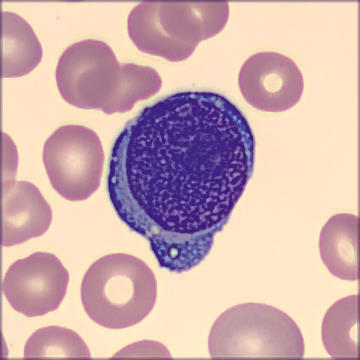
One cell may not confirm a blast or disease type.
Microscope photo of a blood film.
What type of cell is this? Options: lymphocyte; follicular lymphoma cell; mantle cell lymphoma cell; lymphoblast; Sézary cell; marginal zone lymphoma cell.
This is a lymphoblast.